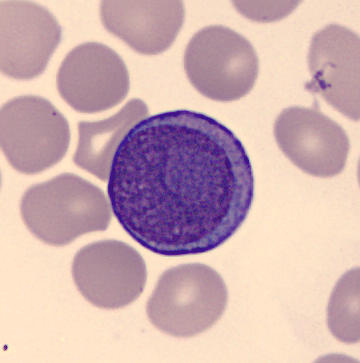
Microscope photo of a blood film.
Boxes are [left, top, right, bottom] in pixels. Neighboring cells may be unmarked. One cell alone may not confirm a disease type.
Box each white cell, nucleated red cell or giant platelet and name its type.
Myeloblast: [105, 108, 256, 256]